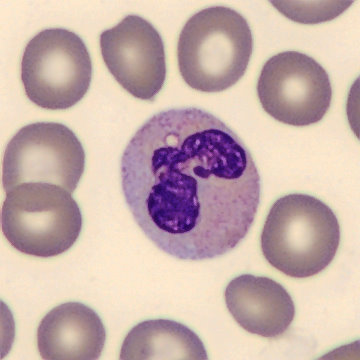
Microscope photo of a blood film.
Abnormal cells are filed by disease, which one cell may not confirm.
Cell type: neutrophil.